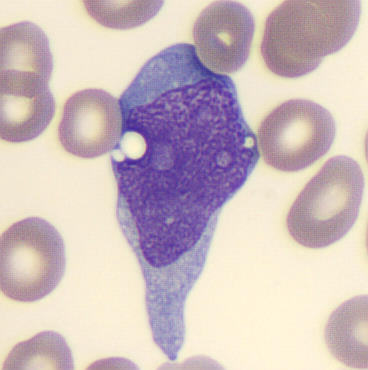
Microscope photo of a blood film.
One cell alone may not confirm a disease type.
The cell is a myeloblast.